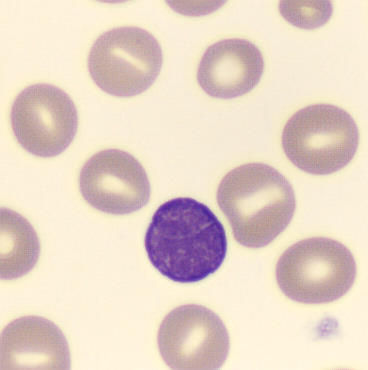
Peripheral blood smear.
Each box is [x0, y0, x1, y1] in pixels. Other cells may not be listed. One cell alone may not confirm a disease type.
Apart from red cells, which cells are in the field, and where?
Follicular lymphoma cell: [141, 195, 229, 284]